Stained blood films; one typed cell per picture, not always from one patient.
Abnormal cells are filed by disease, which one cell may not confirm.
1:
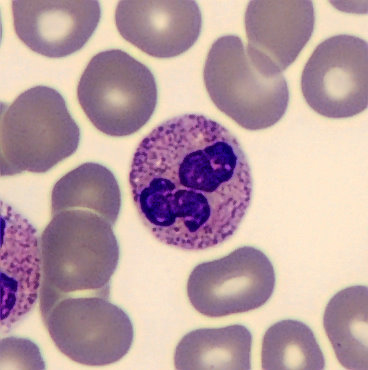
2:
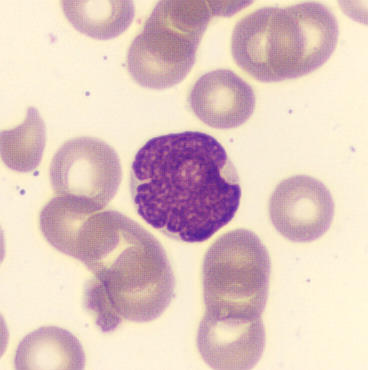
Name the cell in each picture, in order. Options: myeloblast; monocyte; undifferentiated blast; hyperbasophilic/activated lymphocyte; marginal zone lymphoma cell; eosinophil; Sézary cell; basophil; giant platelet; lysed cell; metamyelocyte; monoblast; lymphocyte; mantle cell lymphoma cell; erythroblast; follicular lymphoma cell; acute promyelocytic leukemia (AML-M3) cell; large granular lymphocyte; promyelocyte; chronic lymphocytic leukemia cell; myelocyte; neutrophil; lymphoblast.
1: neutrophil
2: lymphoblast